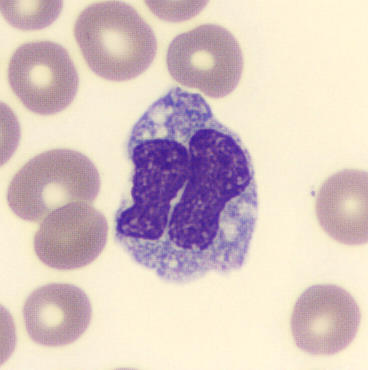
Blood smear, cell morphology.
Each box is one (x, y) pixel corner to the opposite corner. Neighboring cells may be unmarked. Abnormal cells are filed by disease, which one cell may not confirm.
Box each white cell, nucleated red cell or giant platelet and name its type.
Monocyte: (110, 85) to (261, 288)